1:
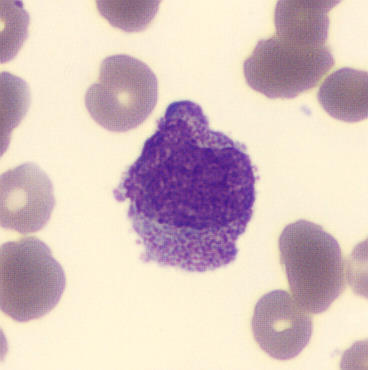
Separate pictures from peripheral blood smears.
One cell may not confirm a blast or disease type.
Acute promyelocytic leukemia (AML-M3) cell.
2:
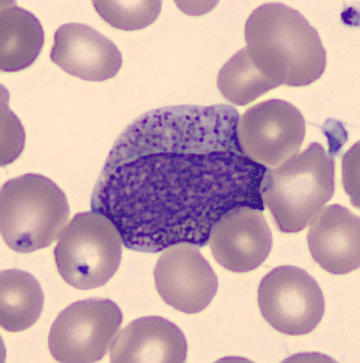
Myelocyte.
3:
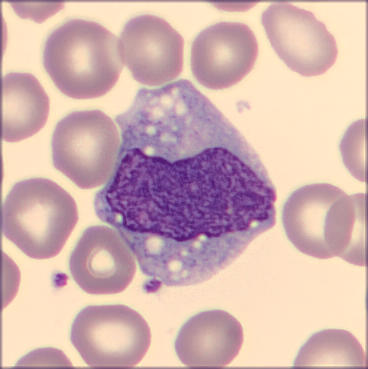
Monocyte.